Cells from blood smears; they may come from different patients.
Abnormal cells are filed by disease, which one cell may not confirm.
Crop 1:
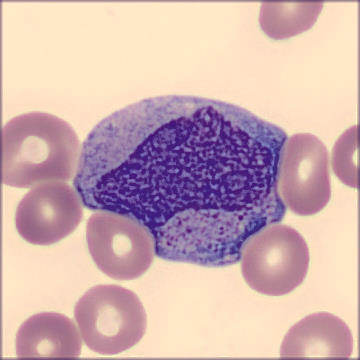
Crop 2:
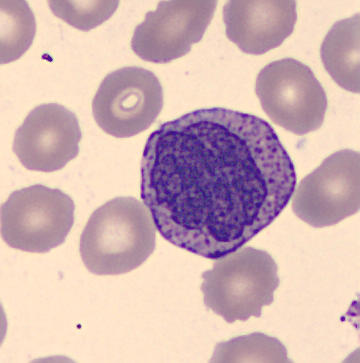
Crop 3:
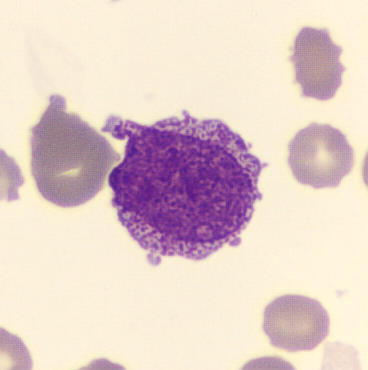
Crop 1: acute promyelocytic leukemia (AML-M3) cell
Crop 2: acute promyelocytic leukemia (AML-M3) cell
Crop 3: acute promyelocytic leukemia (AML-M3) cell